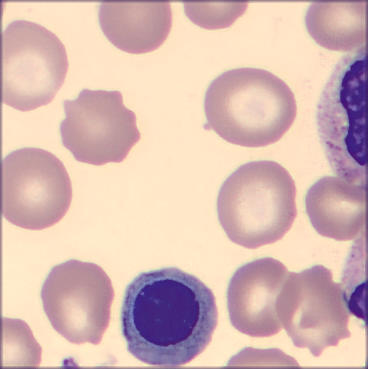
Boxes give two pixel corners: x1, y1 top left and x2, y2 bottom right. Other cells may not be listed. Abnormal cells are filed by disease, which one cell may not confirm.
Stained blood film.
x1=119 y1=264 x2=218 y2=366: erythroblast